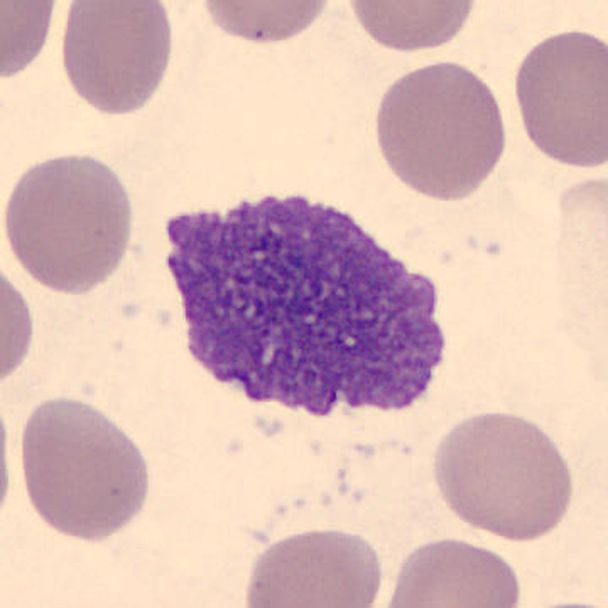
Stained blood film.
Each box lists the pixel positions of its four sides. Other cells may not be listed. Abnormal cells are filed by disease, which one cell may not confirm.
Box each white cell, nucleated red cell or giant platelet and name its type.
Lysed cell: left=165, top=192, right=446, bottom=418